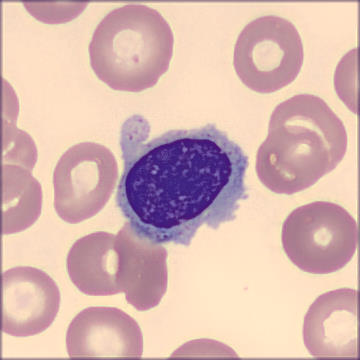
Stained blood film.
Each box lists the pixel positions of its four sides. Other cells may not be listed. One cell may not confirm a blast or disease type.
left=118, top=122, right=250, bottom=247: large granular lymphocyte